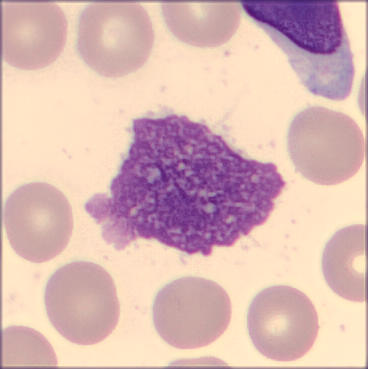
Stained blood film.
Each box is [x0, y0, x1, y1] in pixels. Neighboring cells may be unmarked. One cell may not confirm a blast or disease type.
Lysed cell: [105, 106, 284, 258]